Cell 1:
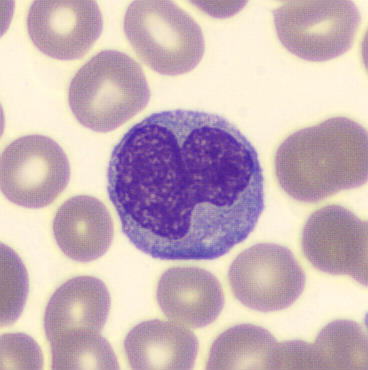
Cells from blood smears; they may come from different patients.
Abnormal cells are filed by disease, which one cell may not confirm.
Monocyte.
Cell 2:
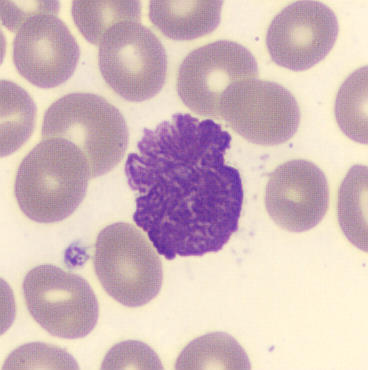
Lysed cell.
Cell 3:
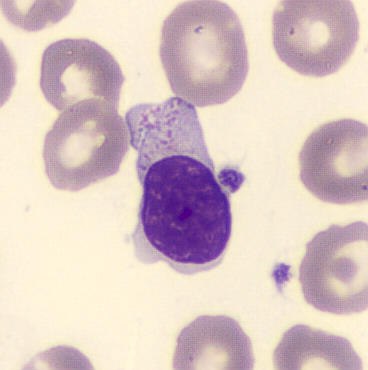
Large granular lymphocyte.